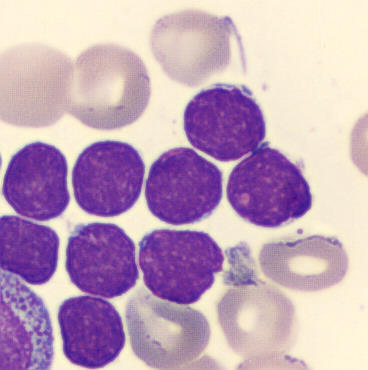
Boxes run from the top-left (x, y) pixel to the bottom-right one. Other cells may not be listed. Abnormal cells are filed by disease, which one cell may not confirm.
Microscope photo of a blood film.
Follicular lymphoma cell: (55, 209) to (140, 296)
Follicular lymphoma cell: (65, 131) to (142, 208)
Follicular lymphoma cell: (130, 233) to (229, 340)
Follicular lymphoma cell: (142, 146) to (224, 225)
Follicular lymphoma cell: (180, 81) to (269, 162)
Follicular lymphoma cell: (225, 144) to (313, 229)
6 cells are marked: follicular lymphoma cell (6).